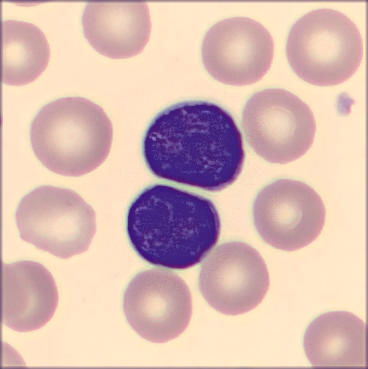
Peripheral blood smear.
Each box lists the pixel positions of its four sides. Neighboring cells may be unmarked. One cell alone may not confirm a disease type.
Chronic lymphocytic leukemia cell: left=124, top=183, right=221, bottom=269
Chronic lymphocytic leukemia cell: left=140, top=96, right=244, bottom=192